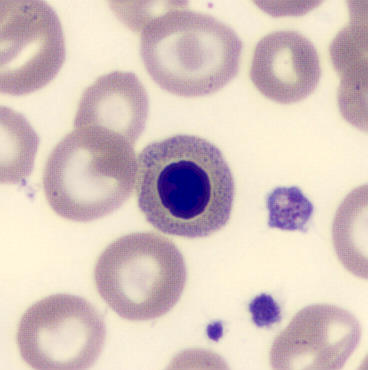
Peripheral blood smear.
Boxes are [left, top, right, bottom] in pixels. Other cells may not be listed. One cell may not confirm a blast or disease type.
[136, 133, 236, 239]: erythroblast